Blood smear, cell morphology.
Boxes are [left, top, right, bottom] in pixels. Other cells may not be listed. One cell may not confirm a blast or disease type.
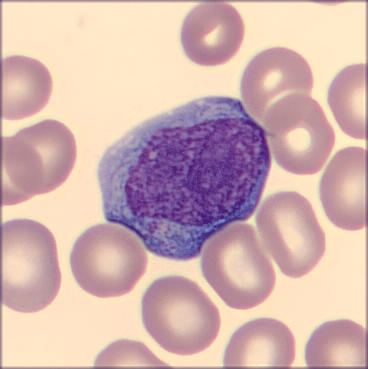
[97, 95, 273, 261]: hyperbasophilic/activated lymphocyte